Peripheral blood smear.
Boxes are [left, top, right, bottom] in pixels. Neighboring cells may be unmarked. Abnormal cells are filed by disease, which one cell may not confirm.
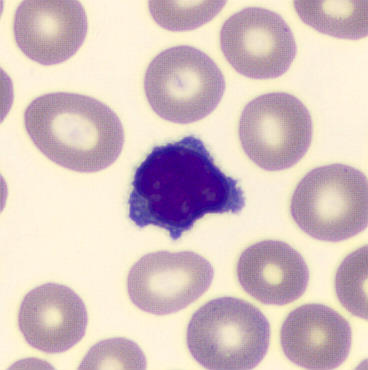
[125, 132, 244, 239]: lymphocyte